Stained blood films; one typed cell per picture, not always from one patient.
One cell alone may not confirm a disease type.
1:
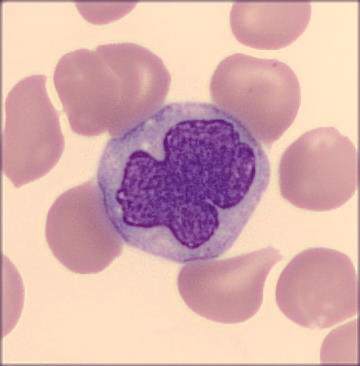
Monocyte.
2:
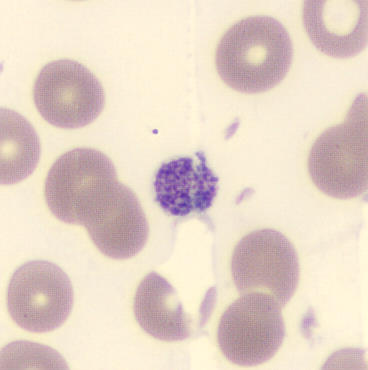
Giant platelet.
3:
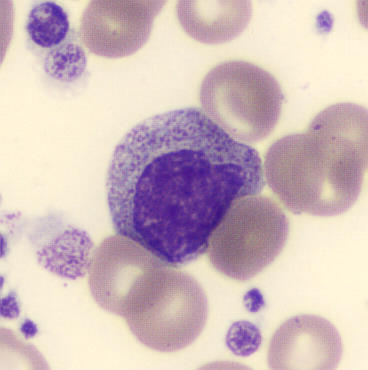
Myelocyte.
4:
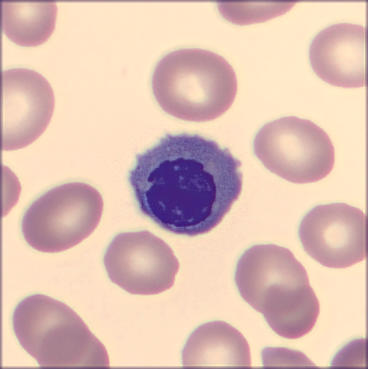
Erythroblast.
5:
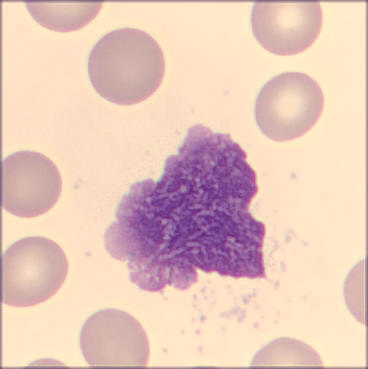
Lysed cell.
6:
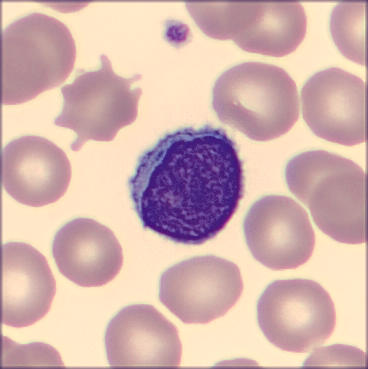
Lymphocyte.